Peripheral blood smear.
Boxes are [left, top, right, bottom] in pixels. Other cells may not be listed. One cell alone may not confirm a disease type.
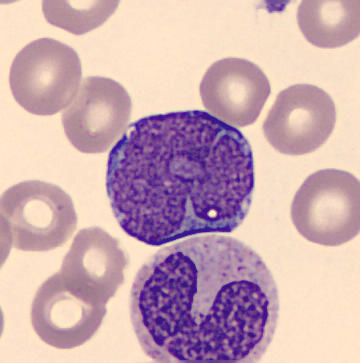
Myeloblast: [103, 105, 255, 247]